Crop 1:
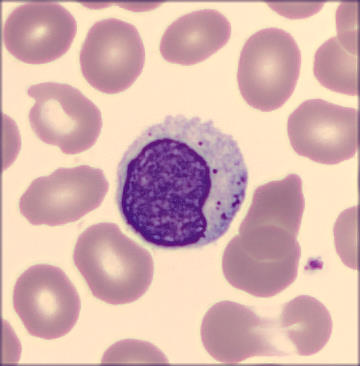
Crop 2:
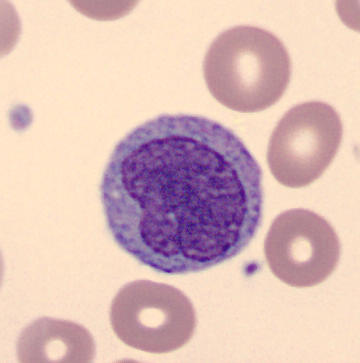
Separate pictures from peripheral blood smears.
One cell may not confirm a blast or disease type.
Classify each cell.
Crop 1: large granular lymphocyte
Crop 2: monoblast